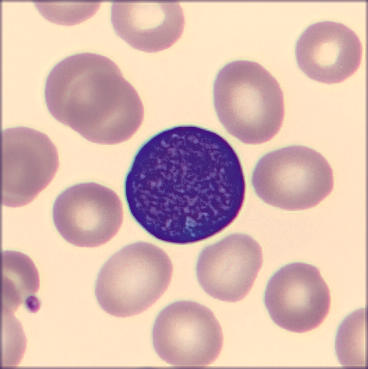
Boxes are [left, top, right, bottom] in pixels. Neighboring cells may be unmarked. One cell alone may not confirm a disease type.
Stained blood film.
[122, 123, 247, 246]: lymphoblast